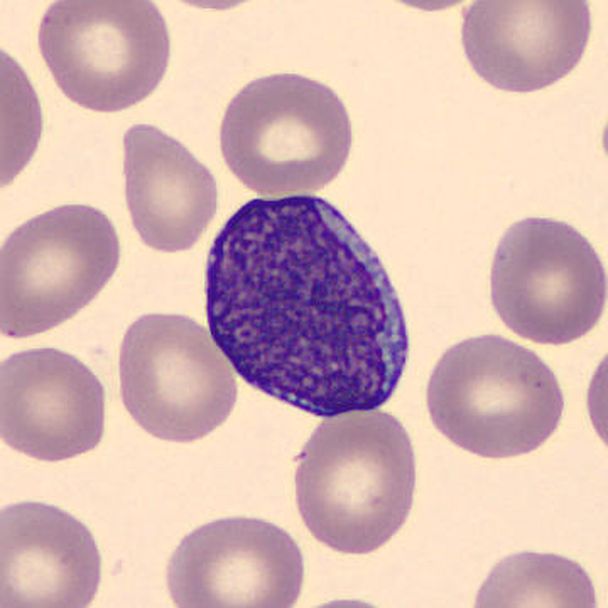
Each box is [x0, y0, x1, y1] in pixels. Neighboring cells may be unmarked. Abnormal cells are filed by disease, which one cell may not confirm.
Peripheral blood smear.
Undifferentiated blast: [203, 192, 412, 420]